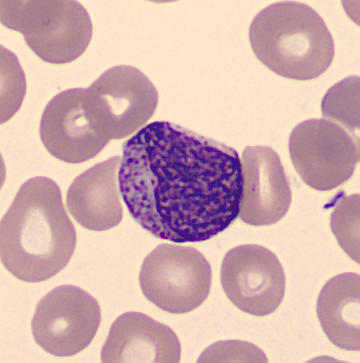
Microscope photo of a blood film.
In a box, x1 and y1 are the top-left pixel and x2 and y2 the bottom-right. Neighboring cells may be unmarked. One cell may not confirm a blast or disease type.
Myelocyte: x1=116 y1=119 x2=243 y2=245